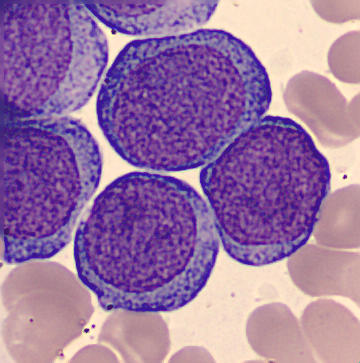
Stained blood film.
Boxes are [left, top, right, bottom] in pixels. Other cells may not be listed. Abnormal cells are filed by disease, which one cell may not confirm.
[0, 112, 102, 262]: monoblast
[72, 171, 221, 313]: monoblast
[94, 26, 272, 175]: monoblast
[201, 118, 330, 265]: monoblast
4 cells are marked: monoblast (4).